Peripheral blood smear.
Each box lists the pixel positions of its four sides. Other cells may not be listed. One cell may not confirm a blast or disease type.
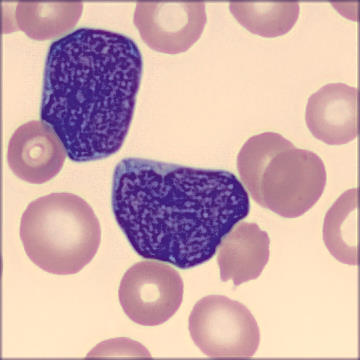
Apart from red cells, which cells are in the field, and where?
Undifferentiated blast: left=39, top=25, right=144, bottom=164
Undifferentiated blast: left=108, top=154, right=249, bottom=270